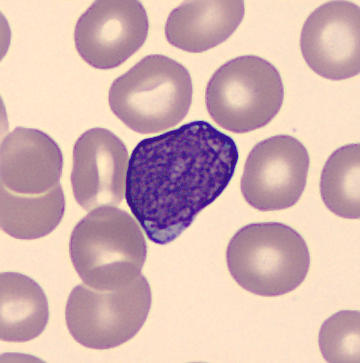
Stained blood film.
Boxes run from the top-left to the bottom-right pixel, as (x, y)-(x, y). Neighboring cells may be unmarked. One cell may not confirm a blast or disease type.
(124, 119)-(238, 245): lymphoblast